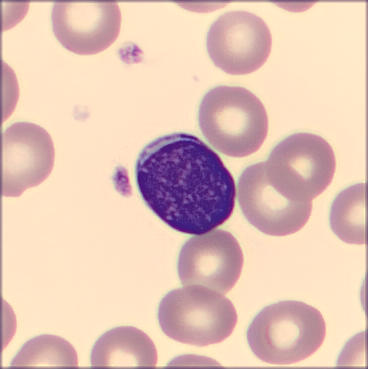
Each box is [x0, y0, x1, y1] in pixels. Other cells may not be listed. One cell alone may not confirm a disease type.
Stained blood film.
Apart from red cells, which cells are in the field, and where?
Lymphoblast: [135, 130, 234, 234]